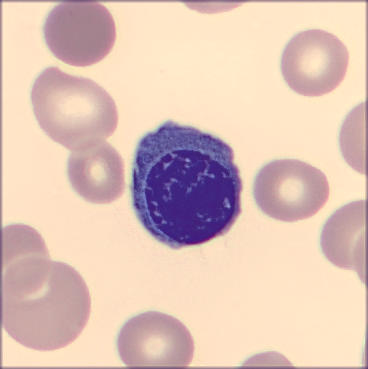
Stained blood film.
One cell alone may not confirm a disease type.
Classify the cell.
The cell is an erythroblast.